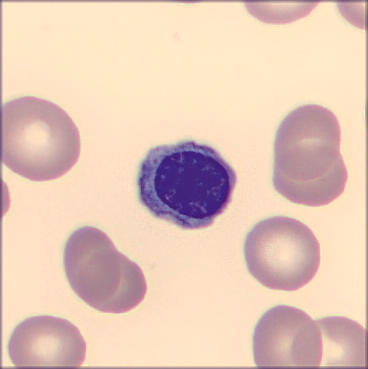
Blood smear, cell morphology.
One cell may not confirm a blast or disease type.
Erythroblast.